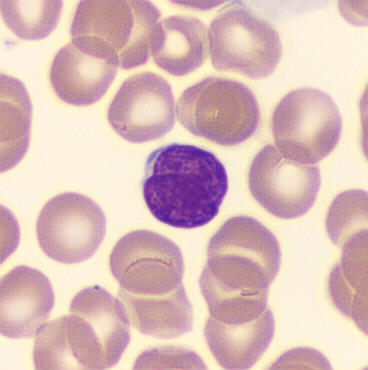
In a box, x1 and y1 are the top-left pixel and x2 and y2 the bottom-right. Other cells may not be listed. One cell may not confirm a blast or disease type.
Microscope photo of a blood film.
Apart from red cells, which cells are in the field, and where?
Sézary cell: x1=138 y1=140 x2=231 y2=230